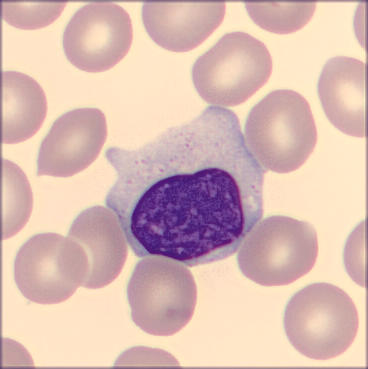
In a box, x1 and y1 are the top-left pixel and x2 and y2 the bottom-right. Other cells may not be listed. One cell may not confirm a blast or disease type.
Peripheral blood smear.
Large granular lymphocyte: x1=105 y1=108 x2=265 y2=268